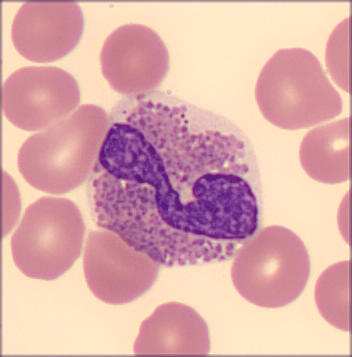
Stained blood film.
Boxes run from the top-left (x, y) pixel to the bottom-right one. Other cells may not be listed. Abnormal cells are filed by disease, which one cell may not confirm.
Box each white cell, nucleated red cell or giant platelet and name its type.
Eosinophil: (86, 88) to (265, 270)